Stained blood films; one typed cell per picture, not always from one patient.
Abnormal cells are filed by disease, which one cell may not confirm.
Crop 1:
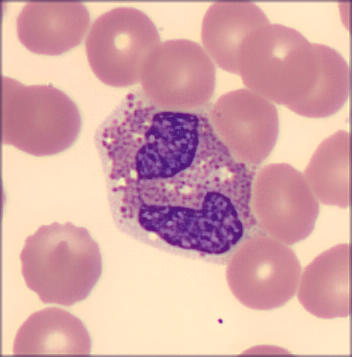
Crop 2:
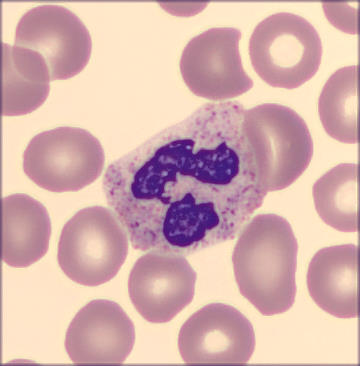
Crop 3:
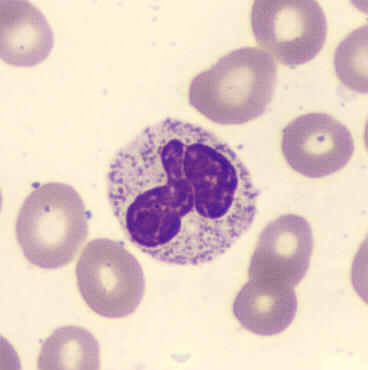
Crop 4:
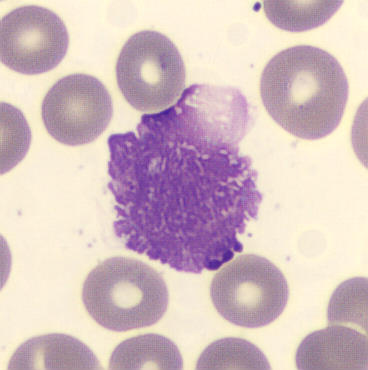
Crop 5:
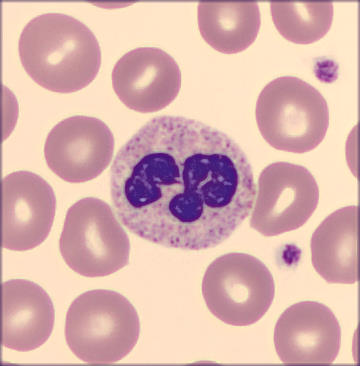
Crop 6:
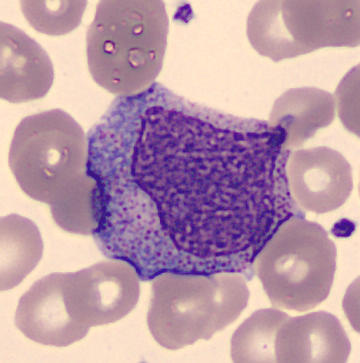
Crop 1: eosinophil
Crop 2: neutrophil
Crop 3: neutrophil
Crop 4: lysed cell
Crop 5: neutrophil
Crop 6: promyelocyte